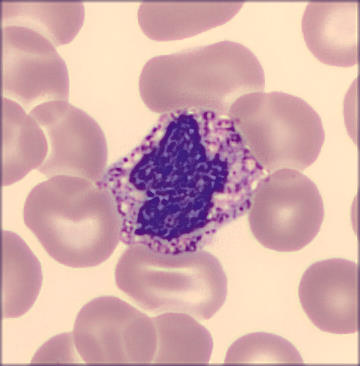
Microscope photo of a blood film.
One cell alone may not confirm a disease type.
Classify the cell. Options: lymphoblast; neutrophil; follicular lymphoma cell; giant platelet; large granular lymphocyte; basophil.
Basophil.